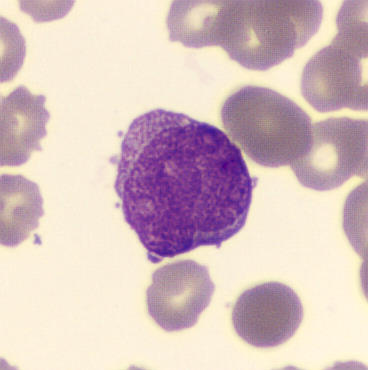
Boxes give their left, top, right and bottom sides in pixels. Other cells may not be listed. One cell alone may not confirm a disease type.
Peripheral blood smear.
Acute promyelocytic leukemia (AML-M3) cell: left=112, top=103, right=254, bottom=265